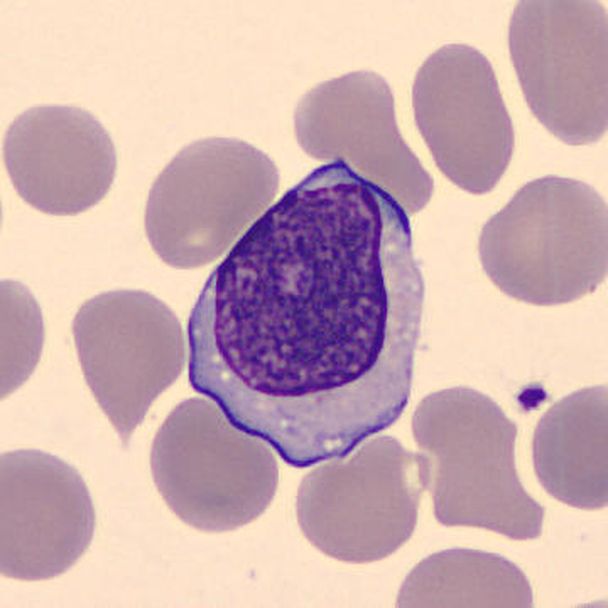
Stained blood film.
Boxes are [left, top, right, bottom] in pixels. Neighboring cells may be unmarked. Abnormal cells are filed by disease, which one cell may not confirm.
[187, 163, 427, 467]: marginal zone lymphoma cell